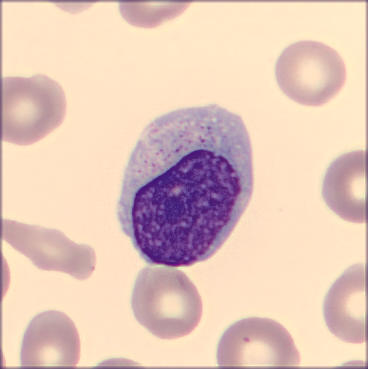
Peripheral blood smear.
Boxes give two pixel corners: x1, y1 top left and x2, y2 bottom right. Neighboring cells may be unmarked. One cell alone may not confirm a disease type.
Large granular lymphocyte: x1=116 y1=104 x2=256 y2=268